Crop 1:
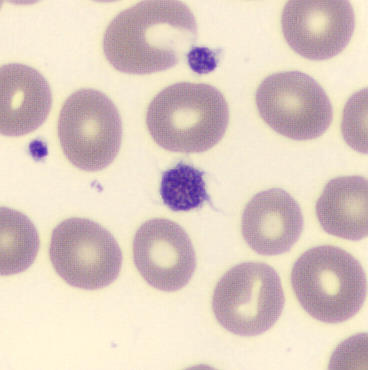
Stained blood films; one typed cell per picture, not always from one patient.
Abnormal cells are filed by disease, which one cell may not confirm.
Giant platelet.
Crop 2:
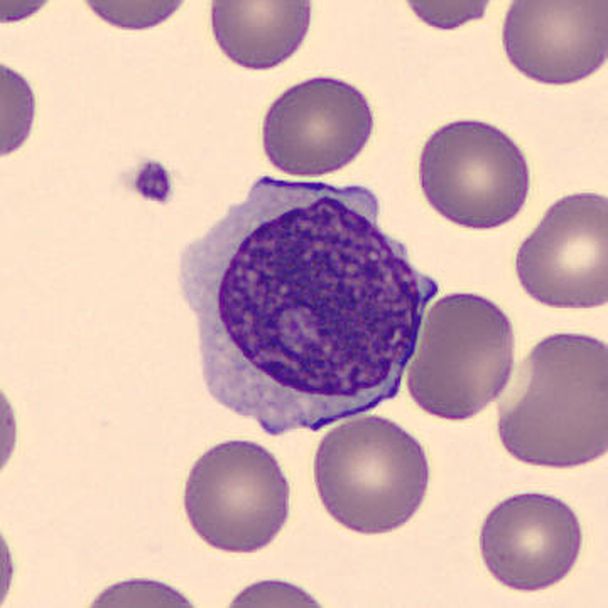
Marginal zone lymphoma cell.
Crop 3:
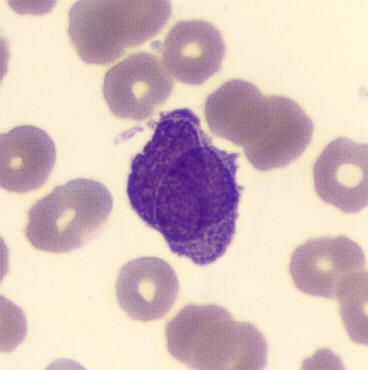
Acute promyelocytic leukemia (AML-M3) cell.
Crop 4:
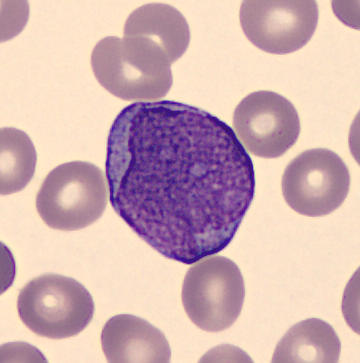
Acute promyelocytic leukemia (AML-M3) cell.